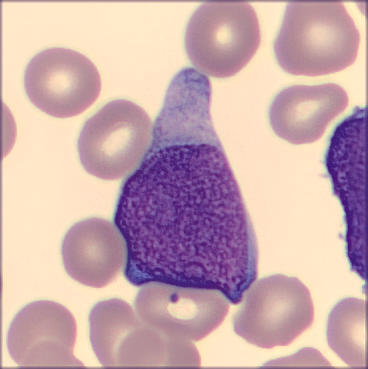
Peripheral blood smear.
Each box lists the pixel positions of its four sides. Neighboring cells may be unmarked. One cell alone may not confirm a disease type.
left=111, top=68, right=258, bottom=308: myeloblast